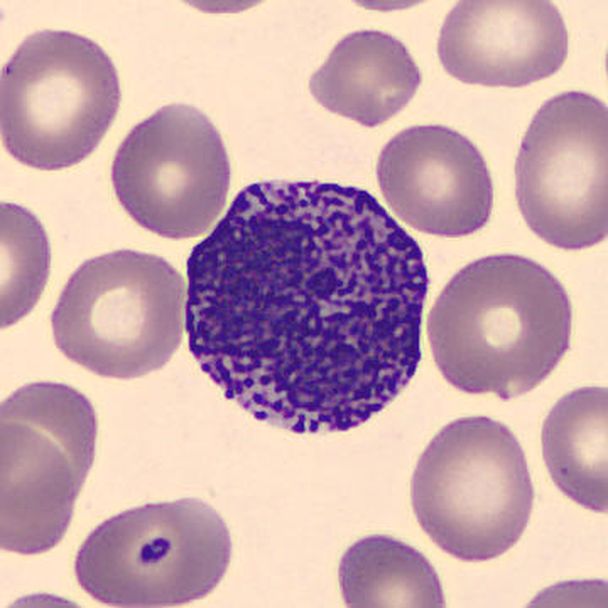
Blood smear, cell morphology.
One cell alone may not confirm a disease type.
Basophil.